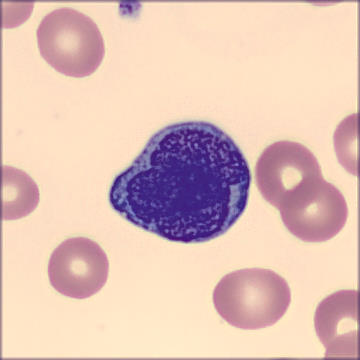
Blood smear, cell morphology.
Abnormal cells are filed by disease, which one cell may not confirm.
The cell is an acute promyelocytic leukemia (AML-M3) cell.